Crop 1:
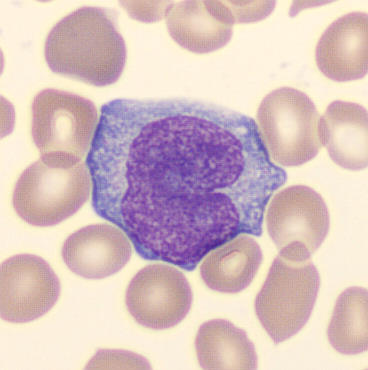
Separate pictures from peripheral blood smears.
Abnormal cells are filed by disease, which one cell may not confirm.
Monoblast.
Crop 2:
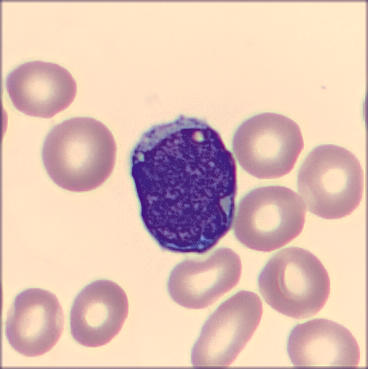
Lymphoblast.
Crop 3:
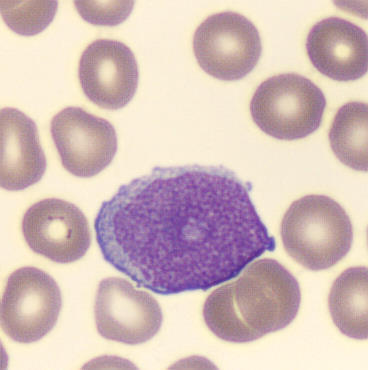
Undifferentiated blast.
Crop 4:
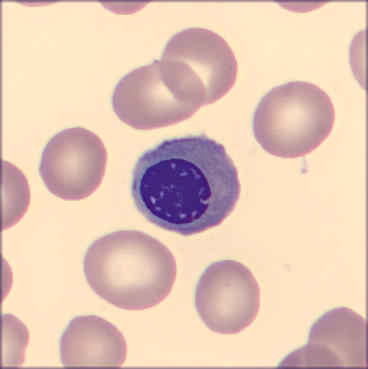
Erythroblast.